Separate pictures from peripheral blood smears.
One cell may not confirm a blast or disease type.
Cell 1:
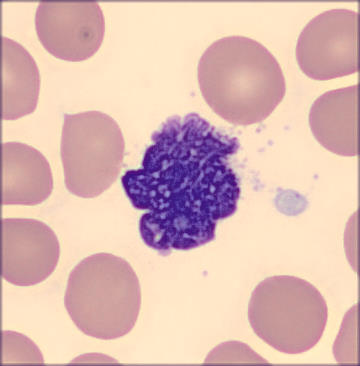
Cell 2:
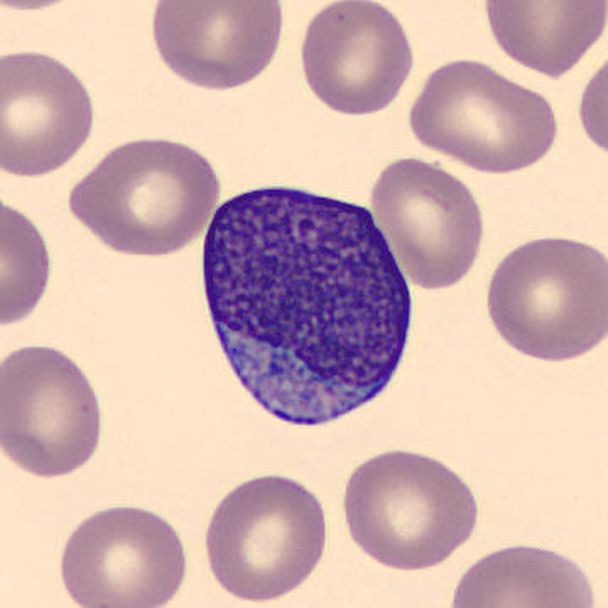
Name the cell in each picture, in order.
Cell 1: lysed cell
Cell 2: myeloblast